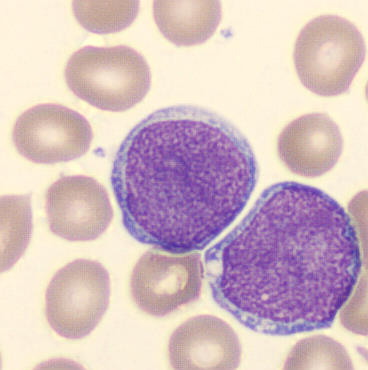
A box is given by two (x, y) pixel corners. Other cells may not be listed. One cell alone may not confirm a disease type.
Stained blood film.
Monoblast: (106, 100)-(259, 255)
Monoblast: (205, 181)-(361, 337)